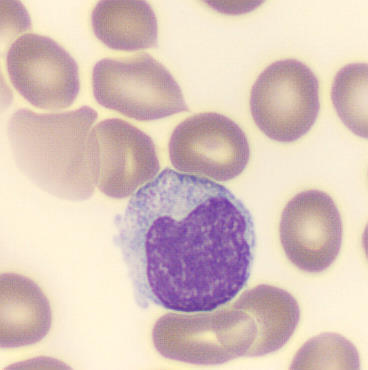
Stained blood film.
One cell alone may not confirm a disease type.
The cell is a large granular lymphocyte.